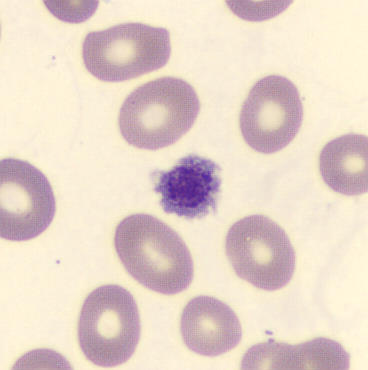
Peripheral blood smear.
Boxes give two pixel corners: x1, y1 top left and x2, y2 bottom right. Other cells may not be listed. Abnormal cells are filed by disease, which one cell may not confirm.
Giant platelet: x1=154 y1=156 x2=223 y2=219